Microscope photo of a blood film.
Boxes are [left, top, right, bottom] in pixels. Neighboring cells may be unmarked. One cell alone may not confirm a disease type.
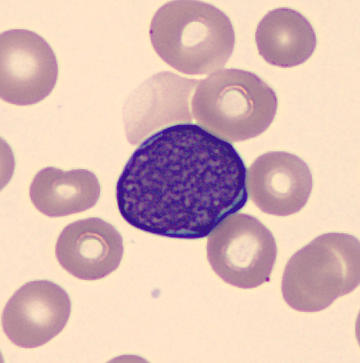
Lymphoblast: [114, 122, 249, 241]